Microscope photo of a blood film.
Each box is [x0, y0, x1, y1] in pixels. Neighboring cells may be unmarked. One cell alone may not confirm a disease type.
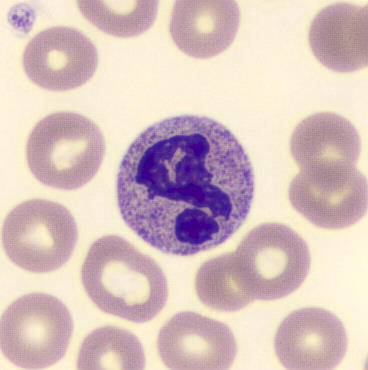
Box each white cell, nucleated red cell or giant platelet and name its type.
Neutrophil: [114, 110, 257, 258]